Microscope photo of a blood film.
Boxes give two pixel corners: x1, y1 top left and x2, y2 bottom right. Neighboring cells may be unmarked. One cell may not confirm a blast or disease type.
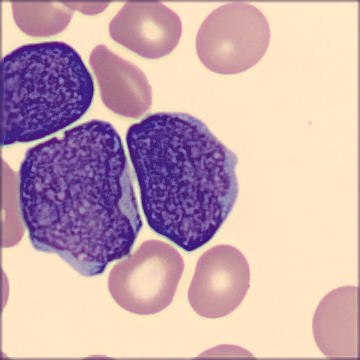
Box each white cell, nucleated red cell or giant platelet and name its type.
3 cells are marked: undifferentiated blast (3).
Undifferentiated blast: x1=0 y1=33 x2=122 y2=144
Undifferentiated blast: x1=17 y1=119 x2=143 y2=276
Undifferentiated blast: x1=125 y1=110 x2=240 y2=252